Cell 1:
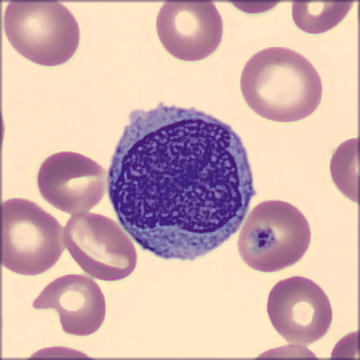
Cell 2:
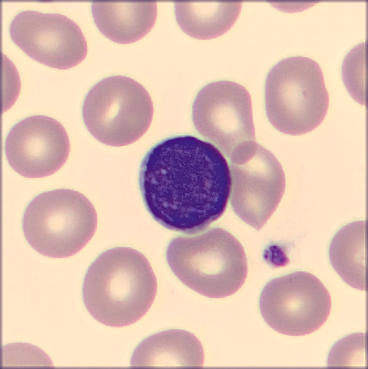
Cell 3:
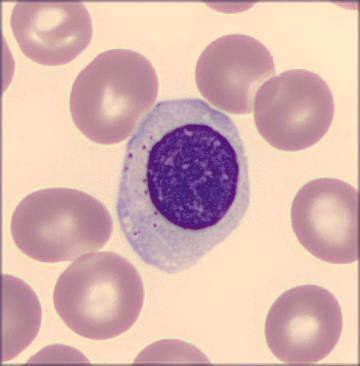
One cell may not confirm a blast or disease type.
Stained blood films; one typed cell per picture, not always from one patient.
Cell 1: acute promyelocytic leukemia (AML-M3) cell
Cell 2: chronic lymphocytic leukemia cell
Cell 3: large granular lymphocyte